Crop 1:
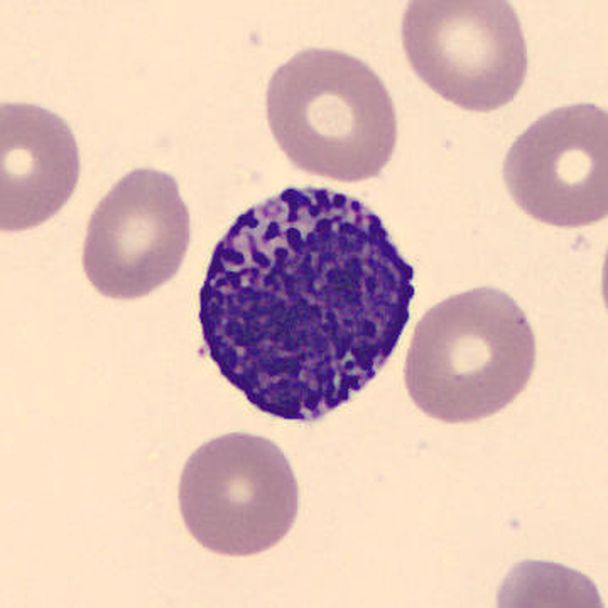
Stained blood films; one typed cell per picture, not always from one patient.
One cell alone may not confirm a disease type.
Basophil.
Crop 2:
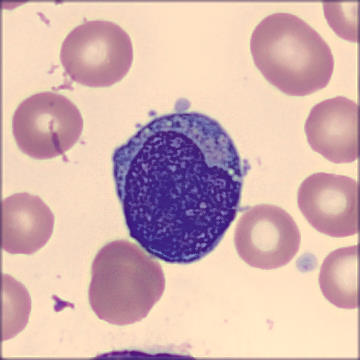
Acute promyelocytic leukemia (AML-M3) cell.
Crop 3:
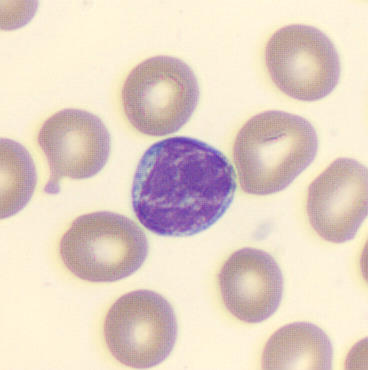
Chronic lymphocytic leukemia cell.
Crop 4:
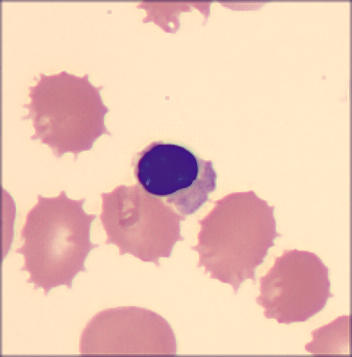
Erythroblast.
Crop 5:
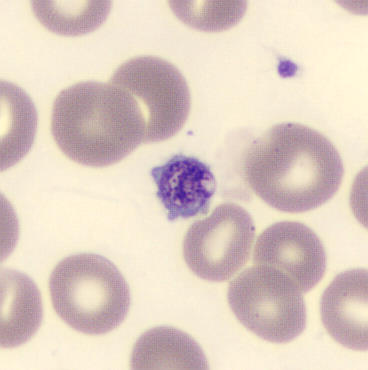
Giant platelet.
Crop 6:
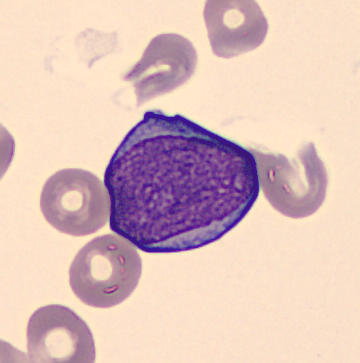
Myeloblast.